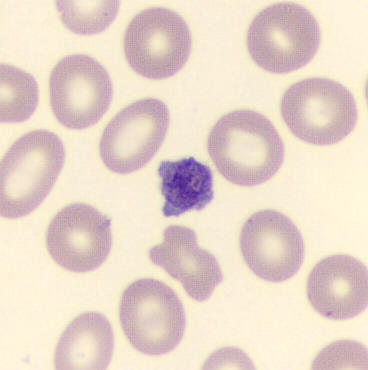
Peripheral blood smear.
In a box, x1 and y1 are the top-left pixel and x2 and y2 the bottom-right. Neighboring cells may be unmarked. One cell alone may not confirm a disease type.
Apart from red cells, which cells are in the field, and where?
Giant platelet: x1=155 y1=155 x2=214 y2=220